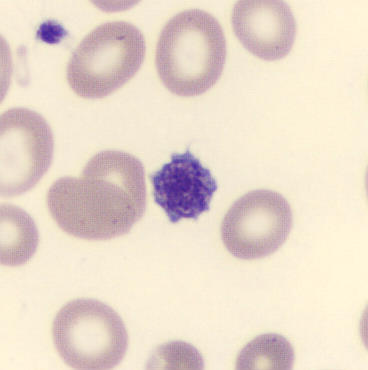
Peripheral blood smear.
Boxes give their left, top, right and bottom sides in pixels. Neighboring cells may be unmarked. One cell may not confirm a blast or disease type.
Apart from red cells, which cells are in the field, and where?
Giant platelet: left=149, top=151, right=222, bottom=224